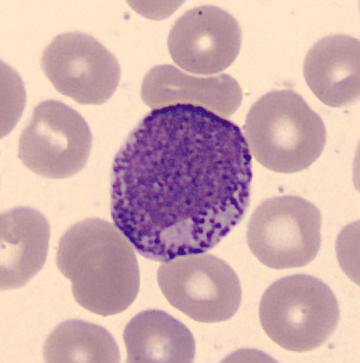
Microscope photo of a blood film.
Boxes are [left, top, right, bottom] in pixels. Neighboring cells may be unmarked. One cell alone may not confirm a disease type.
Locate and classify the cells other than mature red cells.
Basophil: [107, 105, 253, 262]